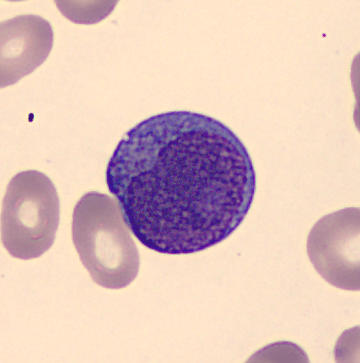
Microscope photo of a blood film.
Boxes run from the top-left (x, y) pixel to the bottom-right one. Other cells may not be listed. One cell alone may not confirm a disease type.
(104, 107) to (257, 253): myeloblast